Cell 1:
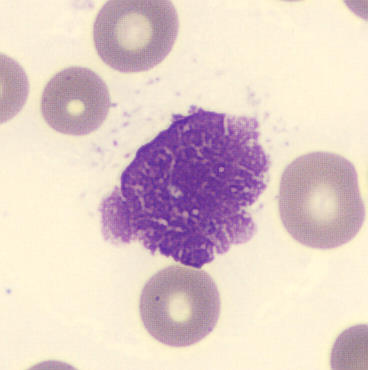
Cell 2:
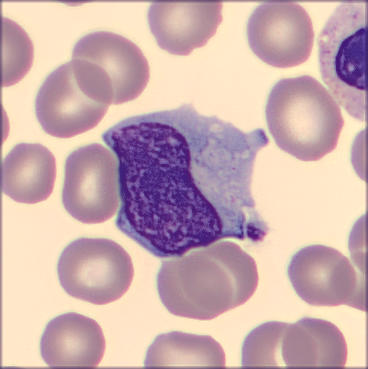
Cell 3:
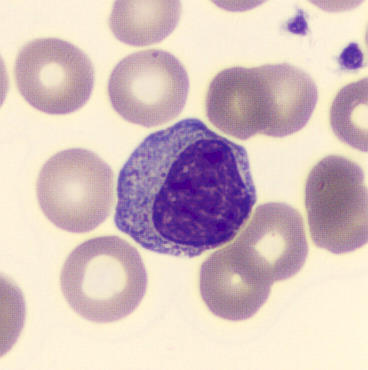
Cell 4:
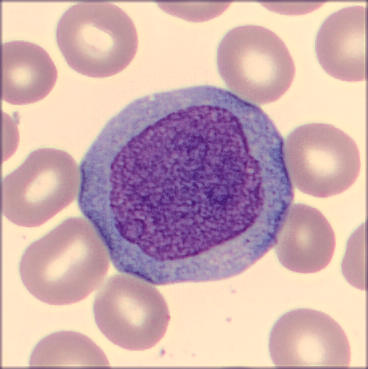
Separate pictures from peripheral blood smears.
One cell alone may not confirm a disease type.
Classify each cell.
Cell 1: lysed cell
Cell 2: hyperbasophilic/activated lymphocyte
Cell 3: myelocyte
Cell 4: monoblast